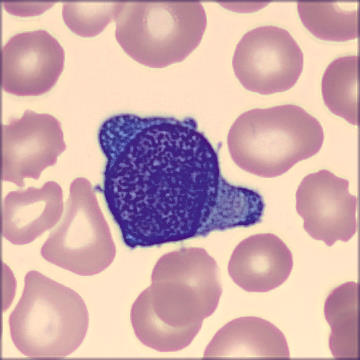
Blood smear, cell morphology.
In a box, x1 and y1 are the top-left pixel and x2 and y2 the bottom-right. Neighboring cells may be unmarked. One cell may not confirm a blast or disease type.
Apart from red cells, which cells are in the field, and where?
Lymphoblast: x1=95 y1=110 x2=256 y2=252